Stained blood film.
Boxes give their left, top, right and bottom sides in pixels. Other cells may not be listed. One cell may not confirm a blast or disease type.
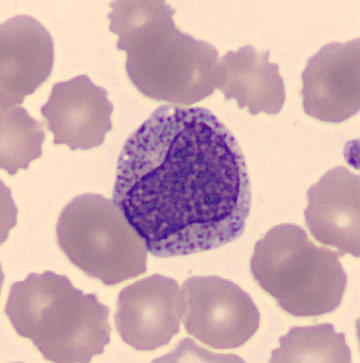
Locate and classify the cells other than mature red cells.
Metamyelocyte: left=111, top=102, right=252, bottom=257